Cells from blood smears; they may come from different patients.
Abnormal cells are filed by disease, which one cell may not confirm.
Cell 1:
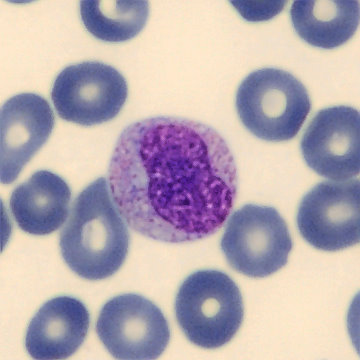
Metamyelocyte.
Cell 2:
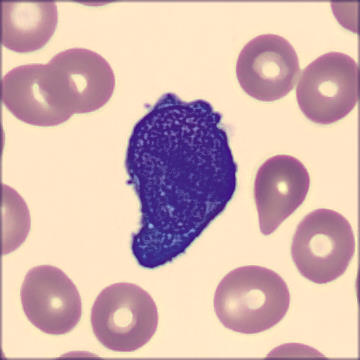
Acute promyelocytic leukemia (AML-M3) cell.